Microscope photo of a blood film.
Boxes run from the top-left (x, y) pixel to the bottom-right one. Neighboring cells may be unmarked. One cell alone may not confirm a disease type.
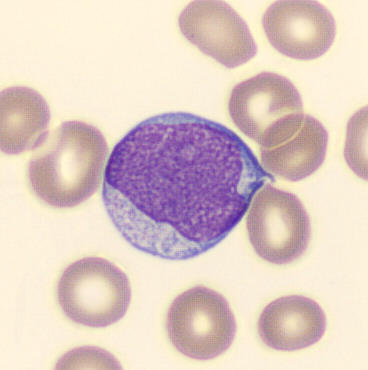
(97, 107) to (264, 265): monoblast